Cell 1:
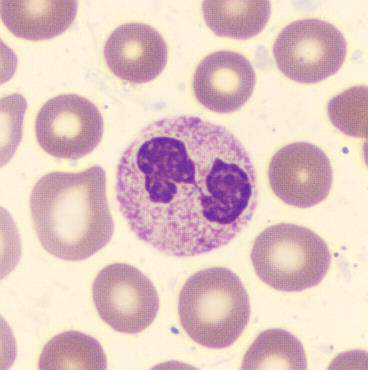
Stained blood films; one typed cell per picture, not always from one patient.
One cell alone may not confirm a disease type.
Neutrophil.
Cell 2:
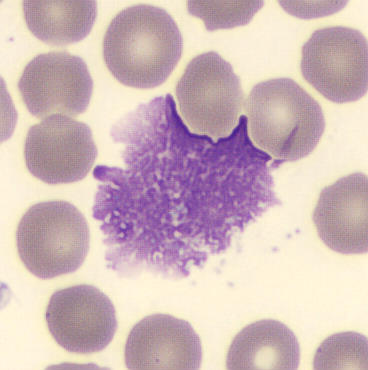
Lysed cell.
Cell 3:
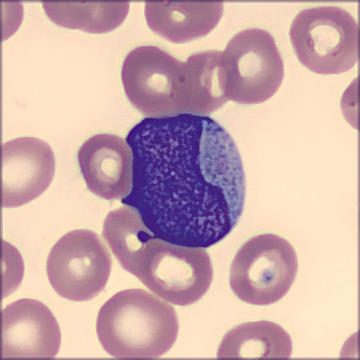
Myeloblast.